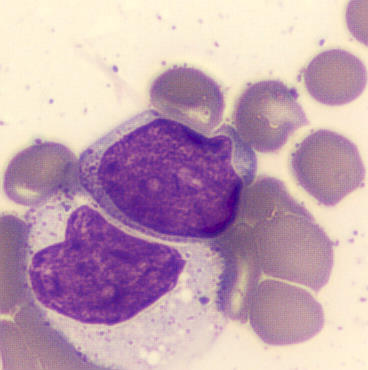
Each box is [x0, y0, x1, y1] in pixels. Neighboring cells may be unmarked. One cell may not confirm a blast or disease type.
Blood smear, cell morphology.
Monocyte: [9, 201, 222, 356]
Monoblast: [76, 109, 258, 243]